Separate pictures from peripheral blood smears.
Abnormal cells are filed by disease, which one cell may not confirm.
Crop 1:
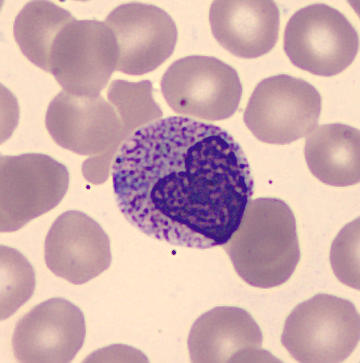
Metamyelocyte.
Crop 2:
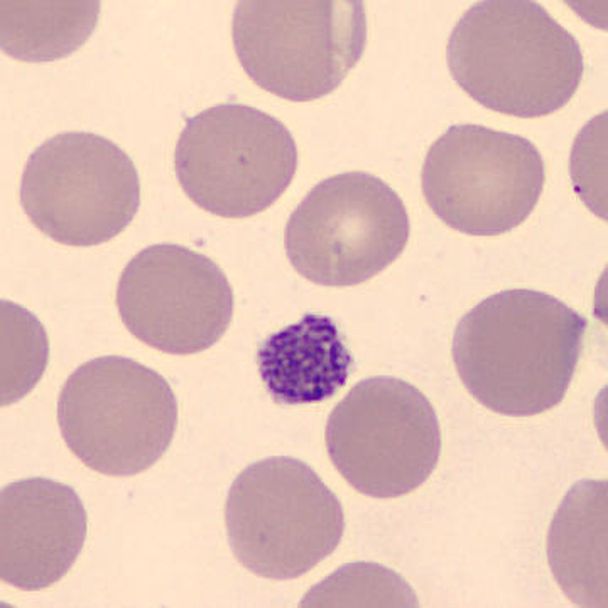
Giant platelet.
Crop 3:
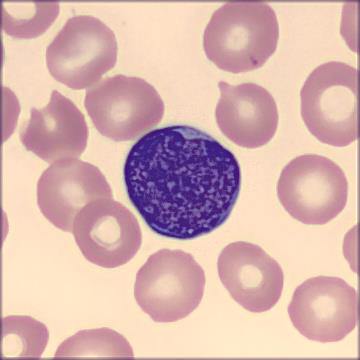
Undifferentiated blast.
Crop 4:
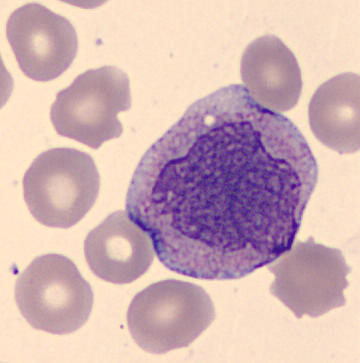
Acute promyelocytic leukemia (AML-M3) cell.